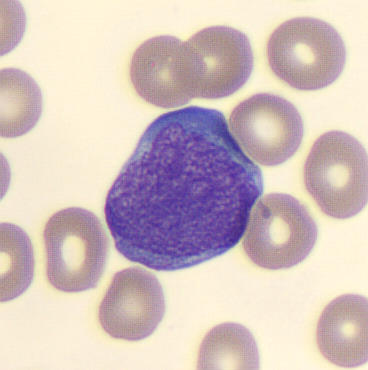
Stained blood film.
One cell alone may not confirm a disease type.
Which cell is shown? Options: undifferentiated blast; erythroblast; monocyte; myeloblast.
This is a myeloblast.